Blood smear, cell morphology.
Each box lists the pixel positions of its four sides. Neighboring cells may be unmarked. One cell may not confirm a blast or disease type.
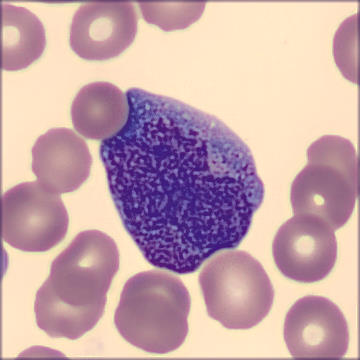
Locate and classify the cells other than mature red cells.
Acute promyelocytic leukemia (AML-M3) cell: left=97, top=87, right=266, bottom=275